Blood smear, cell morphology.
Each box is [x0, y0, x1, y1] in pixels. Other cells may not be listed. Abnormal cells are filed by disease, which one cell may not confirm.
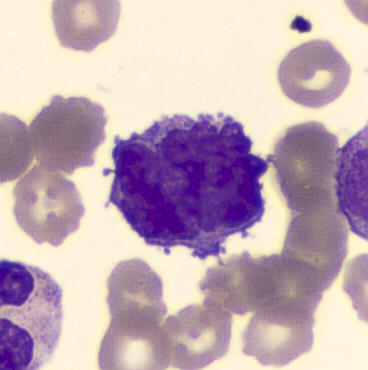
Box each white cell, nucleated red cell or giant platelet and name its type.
Acute promyelocytic leukemia (AML-M3) cell: [108, 107, 268, 258]